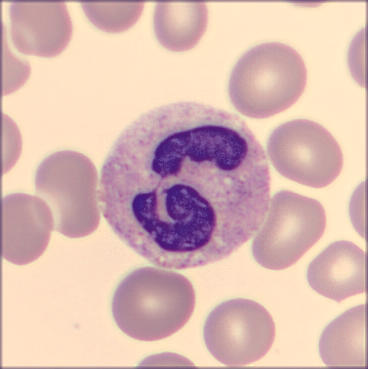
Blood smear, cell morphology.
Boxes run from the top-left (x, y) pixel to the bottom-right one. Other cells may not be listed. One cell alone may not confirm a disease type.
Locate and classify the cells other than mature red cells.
Neutrophil: (98, 99) to (271, 272)